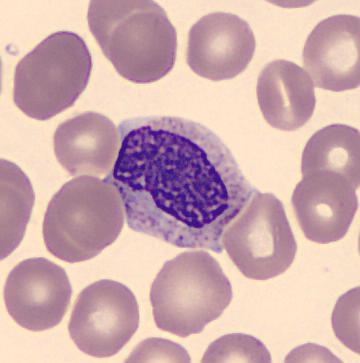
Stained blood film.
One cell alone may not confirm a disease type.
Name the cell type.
This is a metamyelocyte.